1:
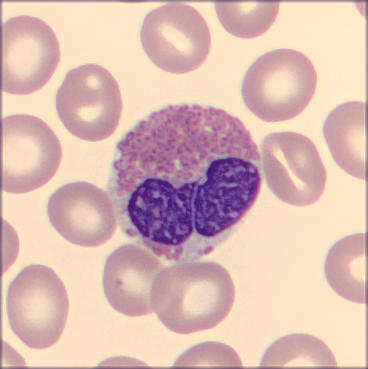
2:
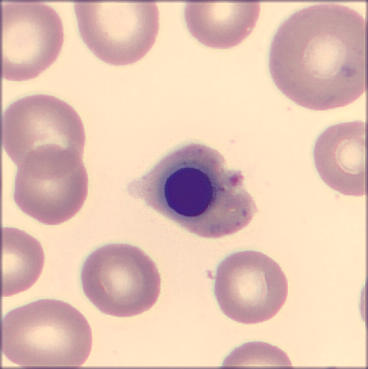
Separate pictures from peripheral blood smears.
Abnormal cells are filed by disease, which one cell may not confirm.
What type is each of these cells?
1: eosinophil
2: erythroblast